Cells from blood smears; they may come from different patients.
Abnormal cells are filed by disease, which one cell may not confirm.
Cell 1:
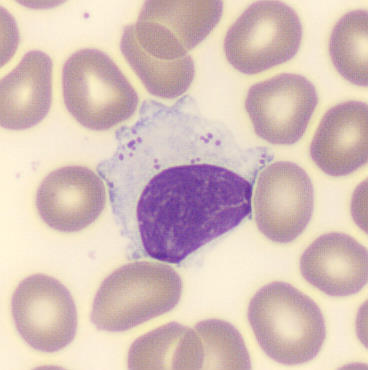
Large granular lymphocyte.
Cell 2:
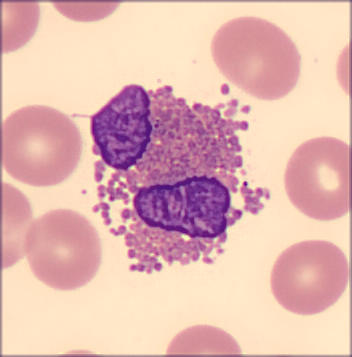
Eosinophil.
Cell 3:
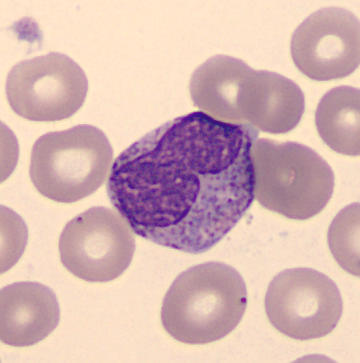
Metamyelocyte.